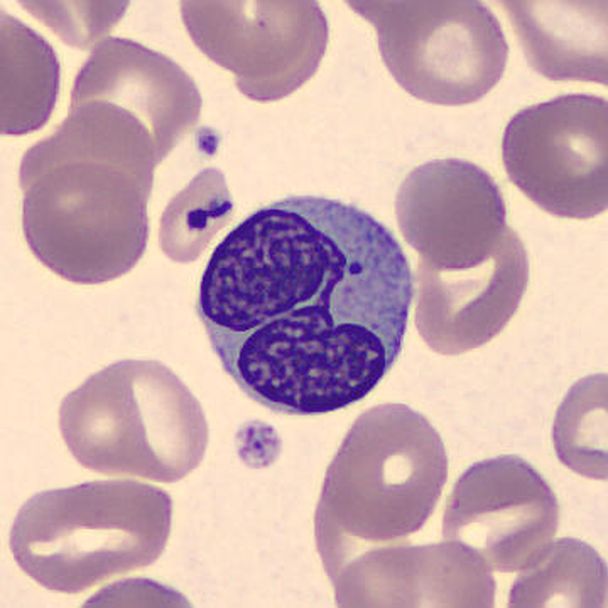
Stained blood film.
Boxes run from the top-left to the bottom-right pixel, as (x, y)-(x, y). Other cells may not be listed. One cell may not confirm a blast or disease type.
Monocyte: (195, 193)-(418, 418)